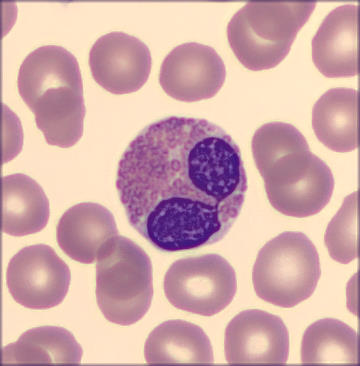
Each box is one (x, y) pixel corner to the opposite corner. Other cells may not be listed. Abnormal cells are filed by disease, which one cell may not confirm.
Blood smear, cell morphology.
Eosinophil: (113, 114) to (250, 255)